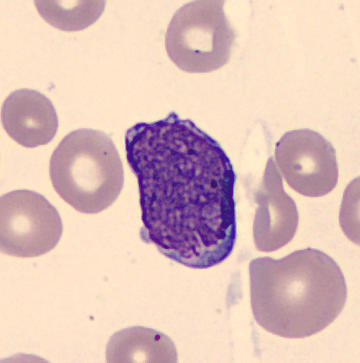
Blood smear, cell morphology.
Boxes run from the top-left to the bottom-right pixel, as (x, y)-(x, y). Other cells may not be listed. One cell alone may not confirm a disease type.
(124, 112)-(238, 269): lymphoblast